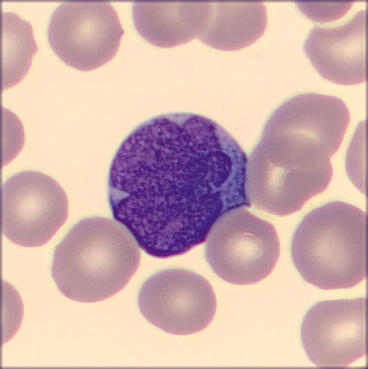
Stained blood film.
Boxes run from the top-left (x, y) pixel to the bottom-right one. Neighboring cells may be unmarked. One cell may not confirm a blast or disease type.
(105, 108) to (249, 259): myeloblast